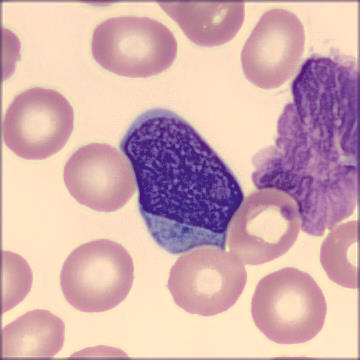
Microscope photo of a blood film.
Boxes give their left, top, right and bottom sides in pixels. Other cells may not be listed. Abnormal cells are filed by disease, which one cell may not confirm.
left=121, top=106, right=245, bottom=256: undifferentiated blast
left=259, top=36, right=360, bottom=249: lysed cell